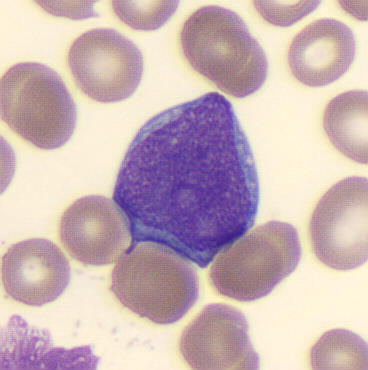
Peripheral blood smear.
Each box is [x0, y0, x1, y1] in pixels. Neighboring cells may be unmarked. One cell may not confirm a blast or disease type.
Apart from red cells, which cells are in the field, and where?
Myeloblast: [109, 86, 265, 269]